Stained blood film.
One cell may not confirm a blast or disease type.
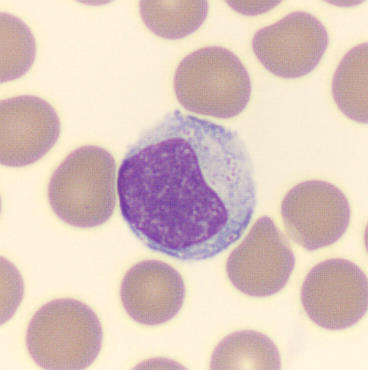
Large granular lymphocyte.